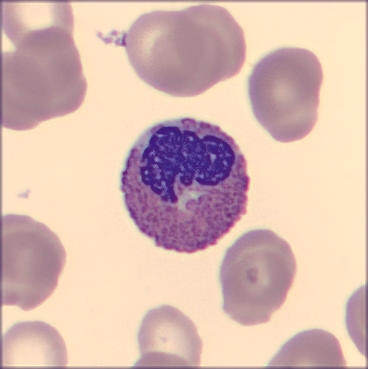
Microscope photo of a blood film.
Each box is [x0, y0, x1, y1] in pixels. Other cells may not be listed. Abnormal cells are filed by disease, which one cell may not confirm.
Eosinophil: [117, 116, 252, 256]